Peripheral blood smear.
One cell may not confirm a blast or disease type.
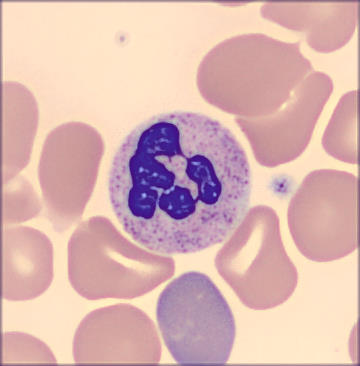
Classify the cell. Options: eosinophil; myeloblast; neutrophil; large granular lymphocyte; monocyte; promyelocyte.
This is a neutrophil.